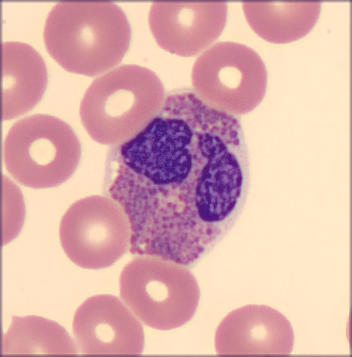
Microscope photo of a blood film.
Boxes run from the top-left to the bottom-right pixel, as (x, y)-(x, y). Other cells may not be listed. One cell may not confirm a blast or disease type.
Eosinophil: (105, 93)-(251, 267)